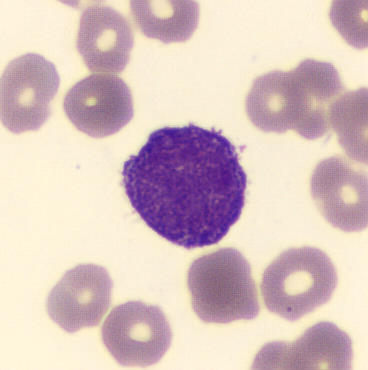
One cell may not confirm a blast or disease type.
Microscope photo of a blood film.
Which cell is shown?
This is an acute promyelocytic leukemia (AML-M3) cell.